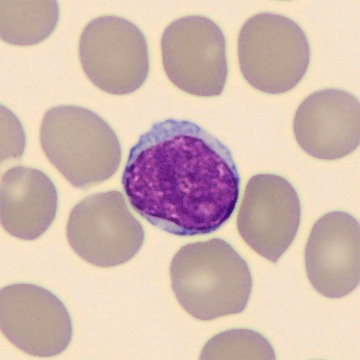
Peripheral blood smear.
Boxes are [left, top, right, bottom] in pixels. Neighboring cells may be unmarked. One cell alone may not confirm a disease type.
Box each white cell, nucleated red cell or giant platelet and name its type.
Chronic lymphocytic leukemia cell: [121, 114, 243, 239]